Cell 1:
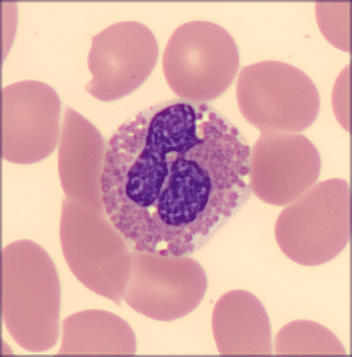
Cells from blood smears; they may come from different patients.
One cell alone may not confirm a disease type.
Eosinophil.
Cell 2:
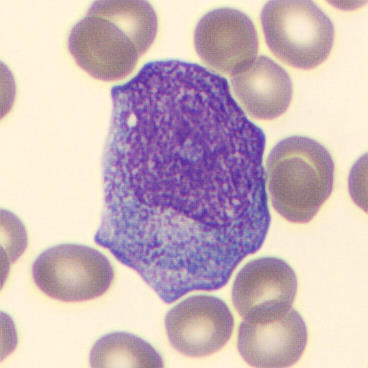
Promyelocyte.
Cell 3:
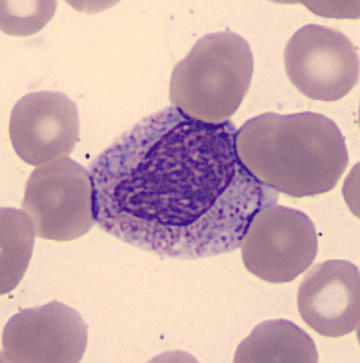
Myelocyte.
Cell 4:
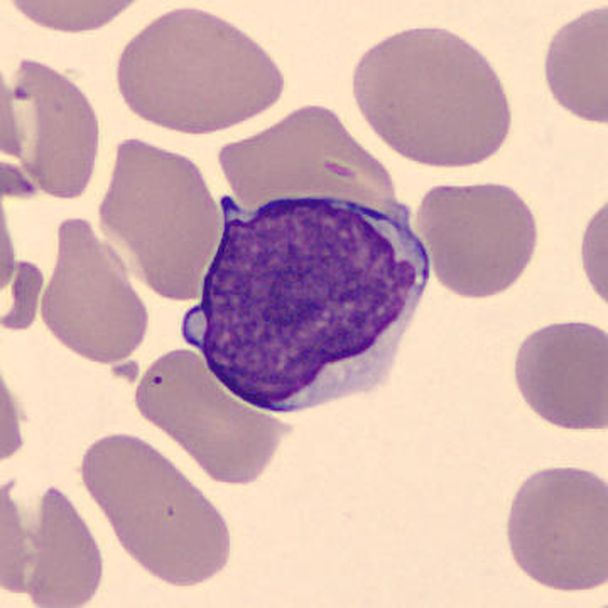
Marginal zone lymphoma cell.